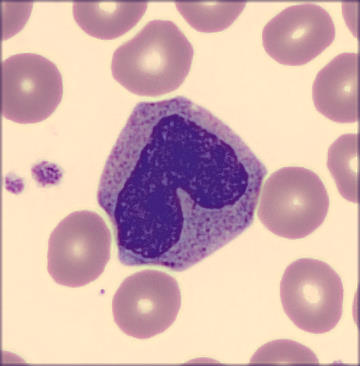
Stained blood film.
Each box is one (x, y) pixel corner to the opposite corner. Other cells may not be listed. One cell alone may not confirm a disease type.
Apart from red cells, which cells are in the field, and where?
Metamyelocyte: (94, 96) to (266, 273)